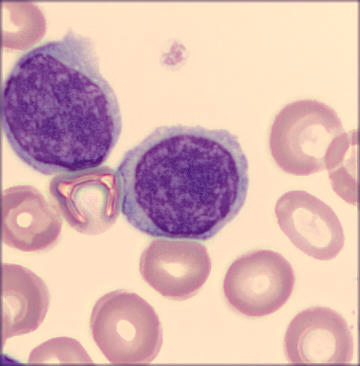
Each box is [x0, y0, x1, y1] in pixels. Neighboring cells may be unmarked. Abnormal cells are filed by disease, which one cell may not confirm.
Blood smear, cell morphology.
[0, 35, 122, 175]: chronic lymphocytic leukemia cell
[0, 352, 38, 365]: chronic lymphocytic leukemia cell
[115, 121, 251, 240]: chronic lymphocytic leukemia cell
3 cells are marked: chronic lymphocytic leukemia cell (3).